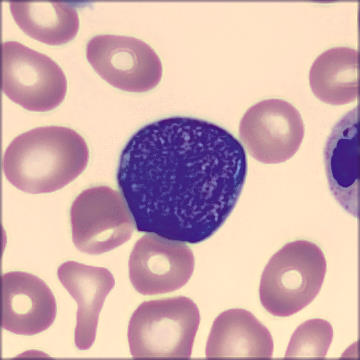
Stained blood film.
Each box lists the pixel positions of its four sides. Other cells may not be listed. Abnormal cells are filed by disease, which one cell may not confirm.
left=115, top=113, right=250, bottom=245: undifferentiated blast